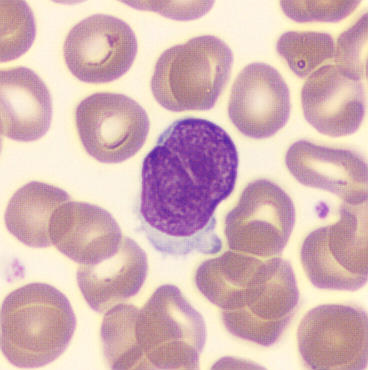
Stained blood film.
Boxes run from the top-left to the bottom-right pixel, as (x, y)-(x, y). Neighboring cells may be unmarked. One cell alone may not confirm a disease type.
Sézary cell: (134, 113)-(242, 257)